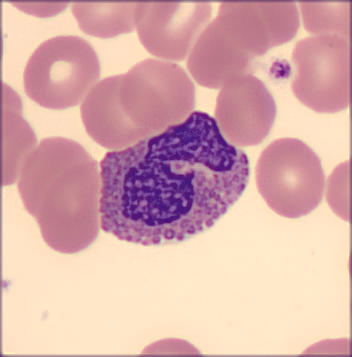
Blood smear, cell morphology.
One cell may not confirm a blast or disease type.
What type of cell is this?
This is an eosinophil.